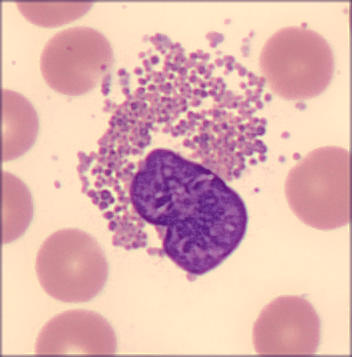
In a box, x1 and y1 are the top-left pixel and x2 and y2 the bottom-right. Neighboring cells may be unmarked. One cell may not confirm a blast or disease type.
Stained blood film.
Eosinophil: x1=81 y1=29 x2=266 y2=280